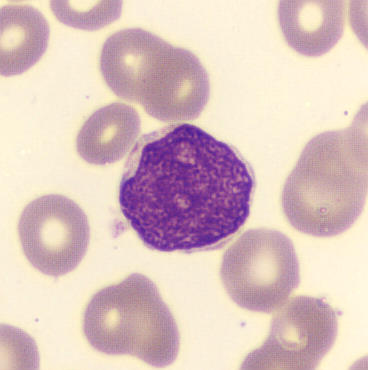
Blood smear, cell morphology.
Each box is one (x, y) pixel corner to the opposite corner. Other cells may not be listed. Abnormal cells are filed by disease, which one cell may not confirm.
Myeloblast: (116, 122) to (258, 258)